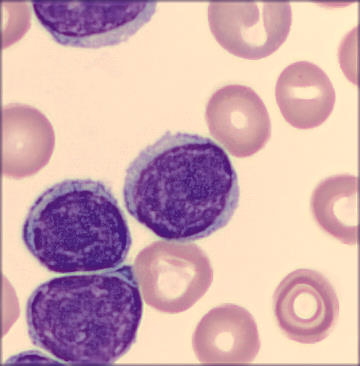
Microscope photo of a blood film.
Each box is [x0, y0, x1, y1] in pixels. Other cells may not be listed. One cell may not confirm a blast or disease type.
4 cells are marked: chronic lymphocytic leukemia cell (4).
Chronic lymphocytic leukemia cell: [20, 175, 129, 275]
Chronic lymphocytic leukemia cell: [25, 267, 141, 365]
Chronic lymphocytic leukemia cell: [27, 0, 162, 49]
Chronic lymphocytic leukemia cell: [123, 129, 239, 241]